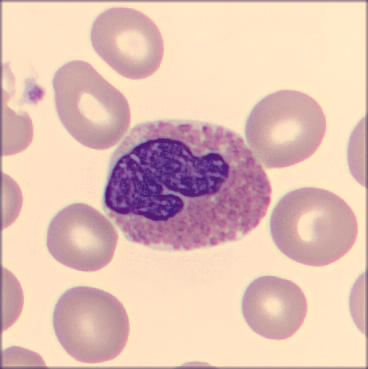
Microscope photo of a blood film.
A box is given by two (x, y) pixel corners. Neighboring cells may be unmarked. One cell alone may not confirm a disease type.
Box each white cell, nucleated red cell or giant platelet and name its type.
Eosinophil: (100, 116)-(271, 254)